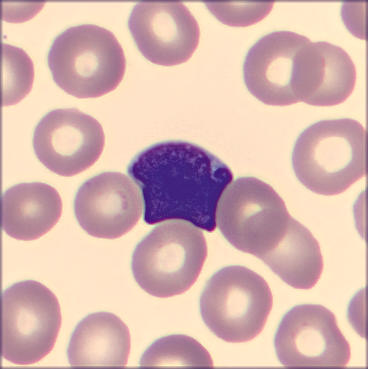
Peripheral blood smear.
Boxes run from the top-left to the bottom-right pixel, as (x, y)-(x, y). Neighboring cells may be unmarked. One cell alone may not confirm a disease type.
Follicular lymphoma cell: (126, 136)-(233, 233)